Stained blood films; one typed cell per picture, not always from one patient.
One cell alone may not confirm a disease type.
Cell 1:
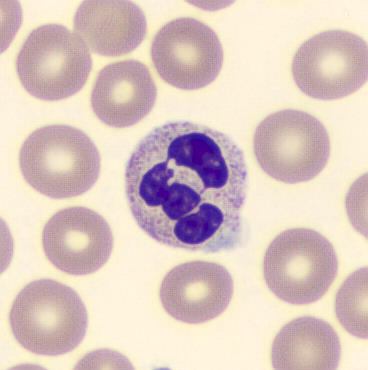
Neutrophil.
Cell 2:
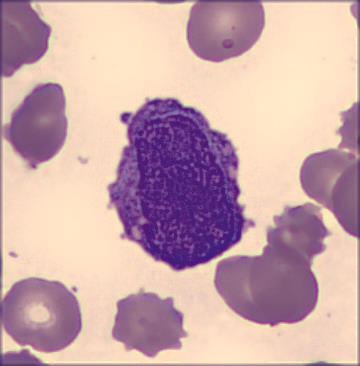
Acute promyelocytic leukemia (AML-M3) cell.
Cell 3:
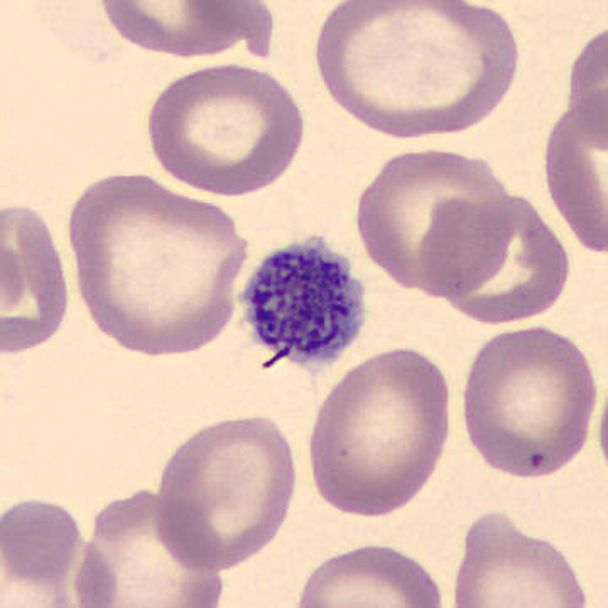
Giant platelet.